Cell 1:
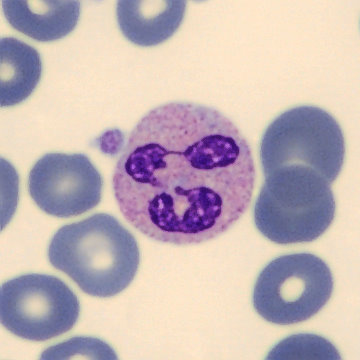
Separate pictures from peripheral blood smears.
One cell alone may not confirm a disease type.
Neutrophil.
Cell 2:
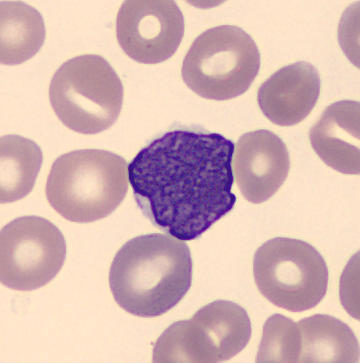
Undifferentiated blast.
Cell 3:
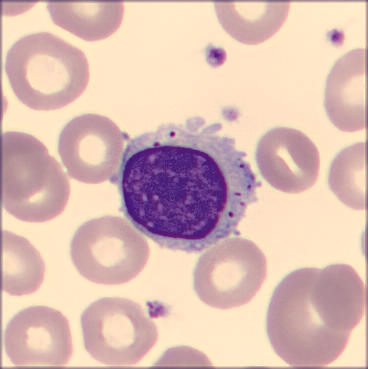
Large granular lymphocyte.
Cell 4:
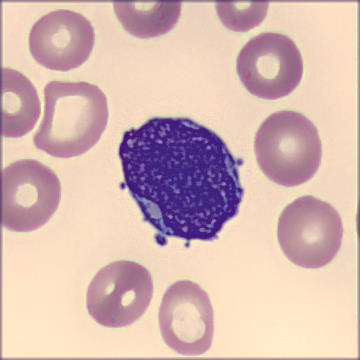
Undifferentiated blast.
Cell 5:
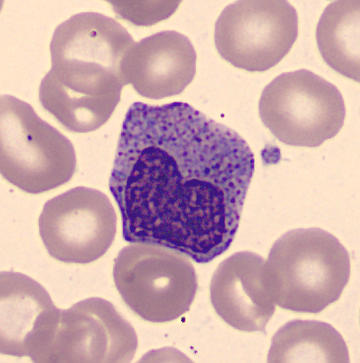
Metamyelocyte.
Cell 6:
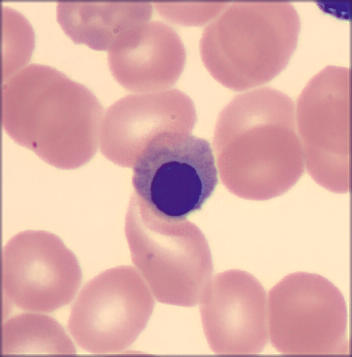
Erythroblast.